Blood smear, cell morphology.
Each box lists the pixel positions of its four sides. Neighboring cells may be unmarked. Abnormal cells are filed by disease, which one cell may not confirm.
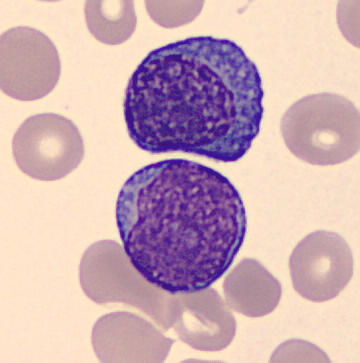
left=102, top=25, right=263, bottom=146: erythroblast
left=113, top=156, right=248, bottom=294: lymphoblast